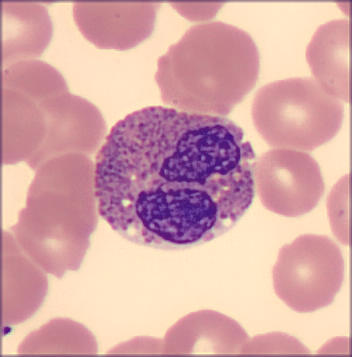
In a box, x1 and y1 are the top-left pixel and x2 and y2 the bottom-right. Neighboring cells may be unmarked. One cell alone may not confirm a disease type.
Microscope photo of a blood film.
Eosinophil: x1=94 y1=101 x2=256 y2=250